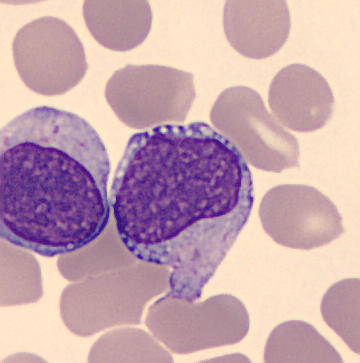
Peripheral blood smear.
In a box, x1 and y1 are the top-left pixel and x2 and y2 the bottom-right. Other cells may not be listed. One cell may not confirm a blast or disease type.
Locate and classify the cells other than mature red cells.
Large granular lymphocyte: x1=0 y1=105 x2=107 y2=261
Hyperbasophilic/activated lymphocyte: x1=109 y1=119 x2=255 y2=301